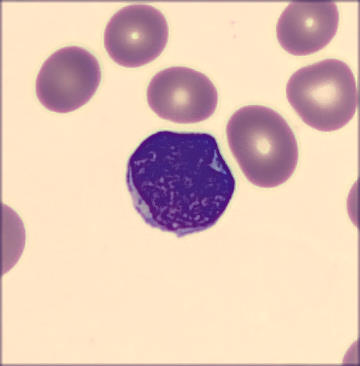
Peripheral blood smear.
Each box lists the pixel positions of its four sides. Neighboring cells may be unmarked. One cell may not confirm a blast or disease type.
left=124, top=128, right=235, bottom=237: follicular lymphoma cell